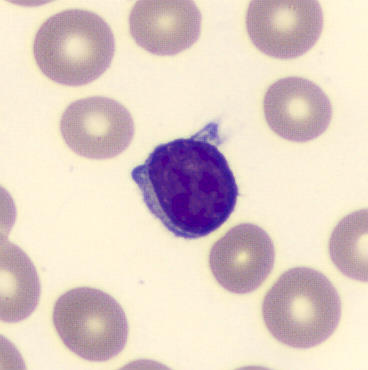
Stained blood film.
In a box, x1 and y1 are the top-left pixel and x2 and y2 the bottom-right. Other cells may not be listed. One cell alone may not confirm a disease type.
Lymphocyte: x1=133 y1=121 x2=240 y2=241